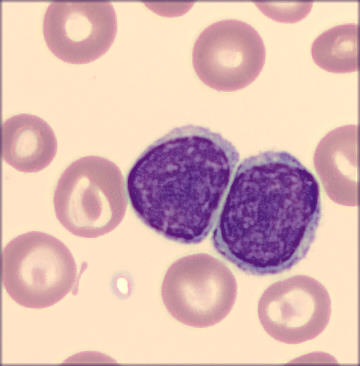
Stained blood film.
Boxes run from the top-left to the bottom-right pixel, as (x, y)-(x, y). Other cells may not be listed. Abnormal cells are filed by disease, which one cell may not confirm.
Chronic lymphocytic leukemia cell: (125, 122)-(238, 244)
Chronic lymphocytic leukemia cell: (213, 149)-(322, 276)